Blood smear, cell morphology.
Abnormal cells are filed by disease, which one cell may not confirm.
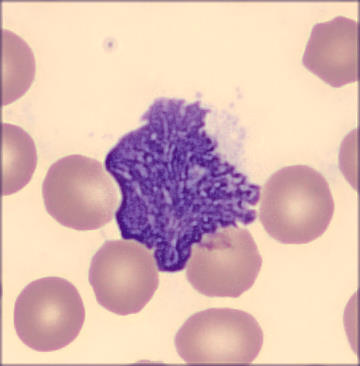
Lysed cell.